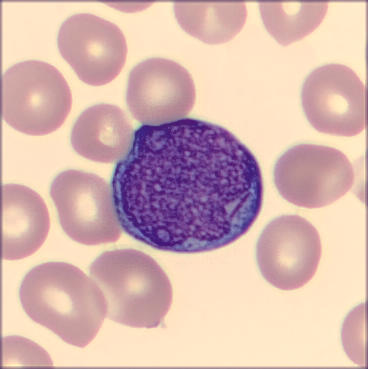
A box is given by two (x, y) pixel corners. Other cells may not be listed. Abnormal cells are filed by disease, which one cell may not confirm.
Stained blood film.
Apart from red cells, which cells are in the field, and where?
Myeloblast: (108, 115)-(265, 257)